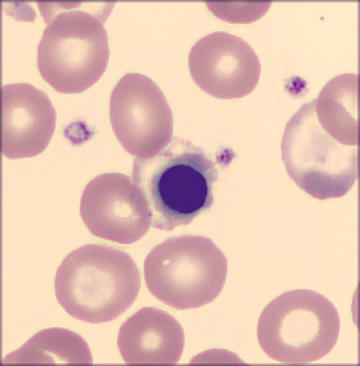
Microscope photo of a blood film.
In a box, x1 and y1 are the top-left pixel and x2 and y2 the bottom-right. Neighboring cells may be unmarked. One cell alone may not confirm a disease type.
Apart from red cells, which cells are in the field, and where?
Erythroblast: x1=132 y1=133 x2=217 y2=231